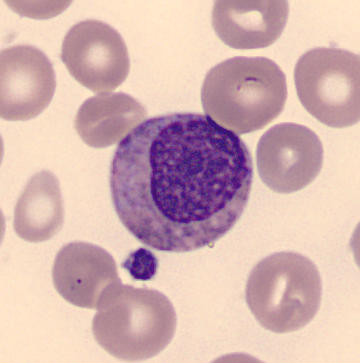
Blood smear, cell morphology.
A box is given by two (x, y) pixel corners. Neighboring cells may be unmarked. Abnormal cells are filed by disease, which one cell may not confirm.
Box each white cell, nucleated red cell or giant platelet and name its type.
Myelocyte: (107, 110)-(255, 255)